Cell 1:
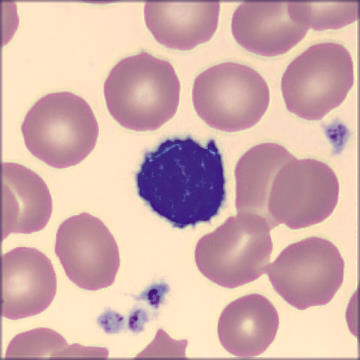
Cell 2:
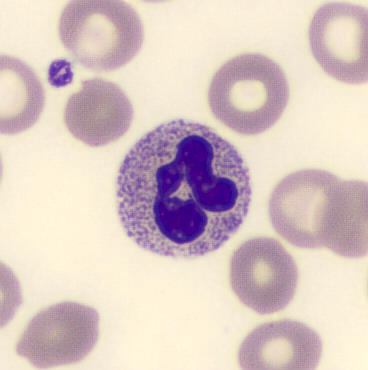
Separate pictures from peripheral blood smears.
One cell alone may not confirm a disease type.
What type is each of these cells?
Cell 1: chronic lymphocytic leukemia cell
Cell 2: neutrophil